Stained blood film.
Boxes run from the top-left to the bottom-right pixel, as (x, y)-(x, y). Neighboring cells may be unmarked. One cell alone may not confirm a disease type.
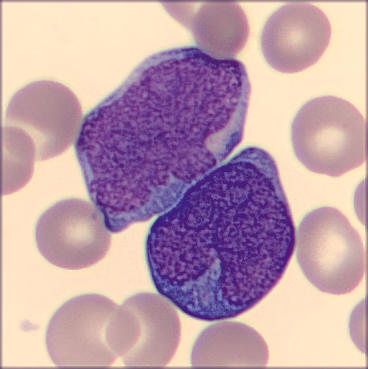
Myeloblast: (75, 46)-(251, 231)
Myeloblast: (142, 146)-(297, 323)